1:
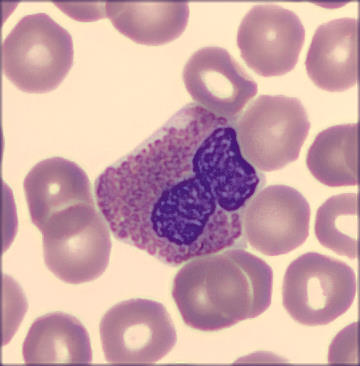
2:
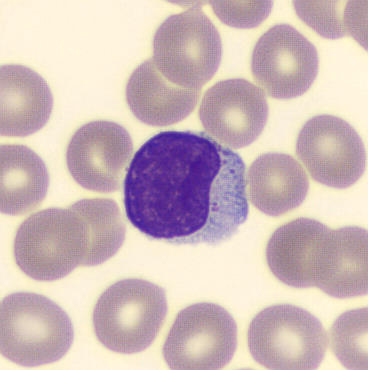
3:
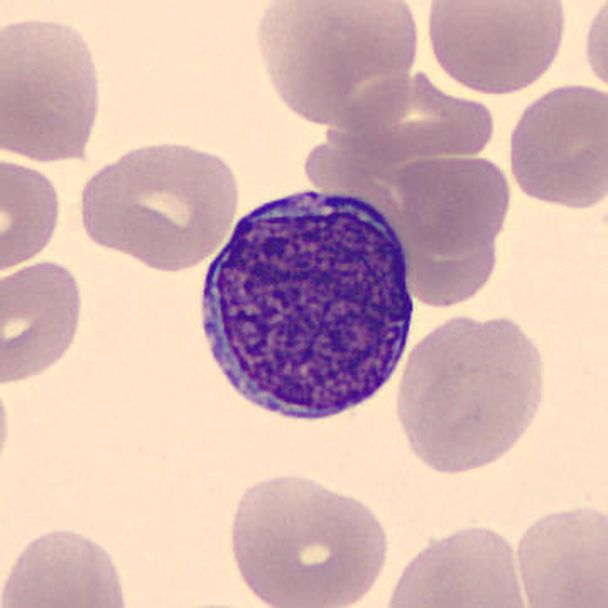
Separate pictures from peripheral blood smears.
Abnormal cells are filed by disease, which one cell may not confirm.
1: eosinophil
2: large granular lymphocyte
3: myeloblast